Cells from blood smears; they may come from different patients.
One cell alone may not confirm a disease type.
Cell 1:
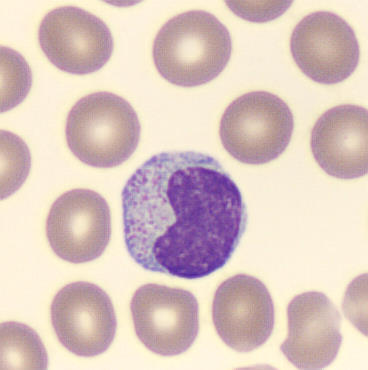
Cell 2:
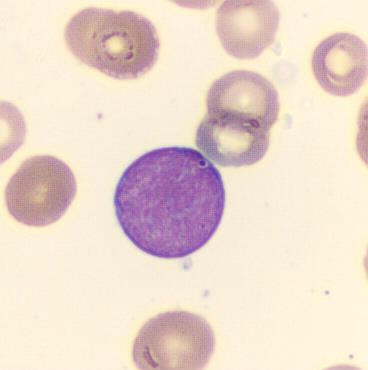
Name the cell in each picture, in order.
Cell 1: large granular lymphocyte
Cell 2: lymphoblast